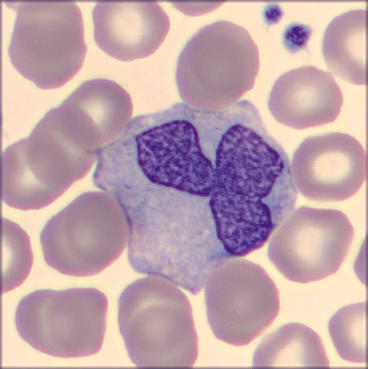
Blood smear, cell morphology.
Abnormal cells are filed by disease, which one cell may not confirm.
Classified as a monocyte.